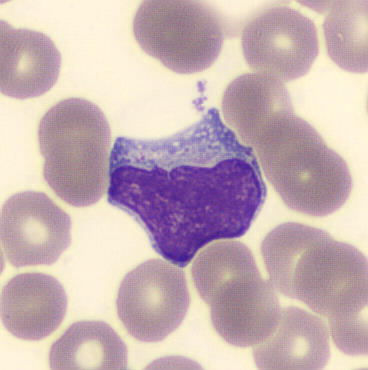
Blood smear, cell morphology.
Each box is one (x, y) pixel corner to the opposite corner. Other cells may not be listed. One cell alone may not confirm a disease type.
Hyperbasophilic/activated lymphocyte: (105, 113) to (268, 266)